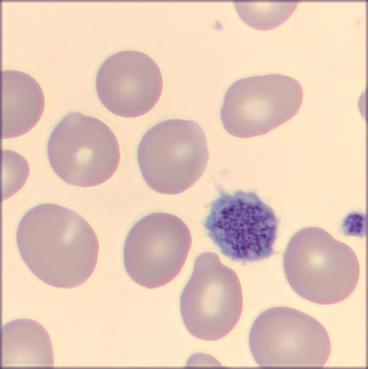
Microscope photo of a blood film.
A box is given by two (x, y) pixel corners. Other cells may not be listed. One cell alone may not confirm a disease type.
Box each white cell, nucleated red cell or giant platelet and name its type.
Giant platelet: (201, 192)-(280, 260)